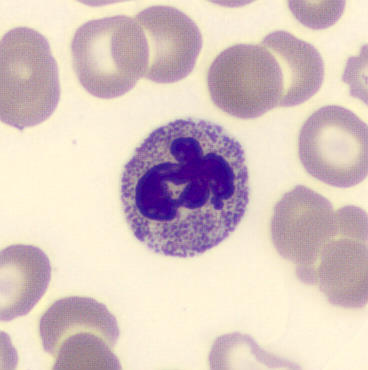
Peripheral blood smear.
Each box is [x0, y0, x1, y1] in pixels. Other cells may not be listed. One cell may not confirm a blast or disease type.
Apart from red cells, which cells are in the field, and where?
Neutrophil: [117, 116, 255, 261]